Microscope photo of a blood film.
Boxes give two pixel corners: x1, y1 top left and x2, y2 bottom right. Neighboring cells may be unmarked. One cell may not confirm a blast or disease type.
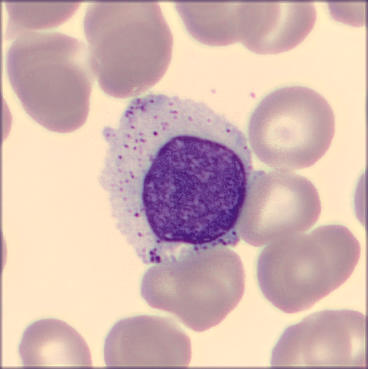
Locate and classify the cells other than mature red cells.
Large granular lymphocyte: x1=98 y1=92 x2=253 y2=267